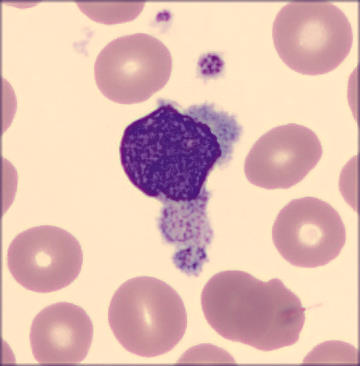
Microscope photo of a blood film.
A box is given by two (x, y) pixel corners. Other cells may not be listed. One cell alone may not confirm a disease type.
Large granular lymphocyte: (117, 99)-(239, 203)